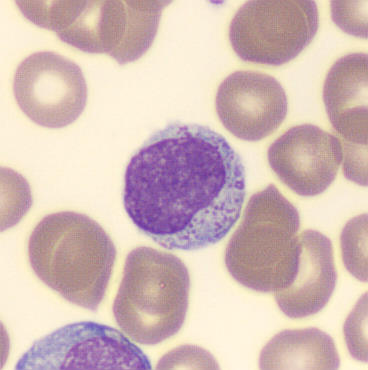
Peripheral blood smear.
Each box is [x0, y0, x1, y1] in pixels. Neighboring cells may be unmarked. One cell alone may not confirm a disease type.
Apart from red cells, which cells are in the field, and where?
Large granular lymphocyte: [9, 321, 157, 369]
Large granular lymphocyte: [120, 120, 250, 254]